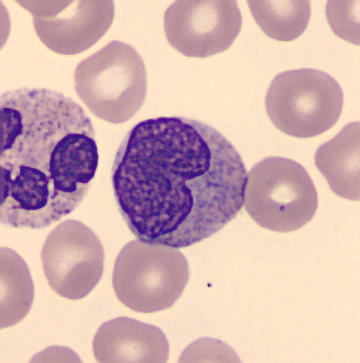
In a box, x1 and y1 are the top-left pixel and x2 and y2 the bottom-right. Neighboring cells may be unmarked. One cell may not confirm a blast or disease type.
Microscope photo of a blood film.
x1=110 y1=112 x2=246 y2=252: metamyelocyte